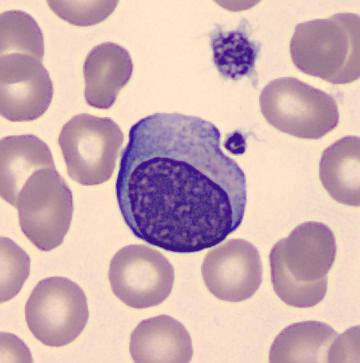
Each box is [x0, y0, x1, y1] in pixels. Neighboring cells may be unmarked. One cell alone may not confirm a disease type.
Microscope photo of a blood film.
Hyperbasophilic/activated lymphocyte: [113, 112, 249, 256]